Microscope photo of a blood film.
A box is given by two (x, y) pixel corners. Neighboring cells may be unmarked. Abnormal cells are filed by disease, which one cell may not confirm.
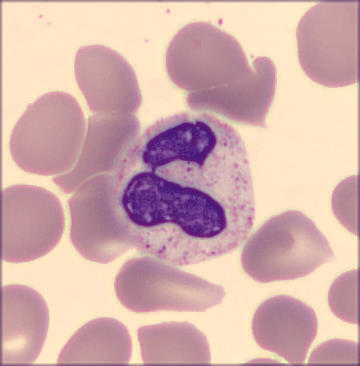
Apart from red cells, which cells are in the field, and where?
Neutrophil: (119, 113)-(256, 269)